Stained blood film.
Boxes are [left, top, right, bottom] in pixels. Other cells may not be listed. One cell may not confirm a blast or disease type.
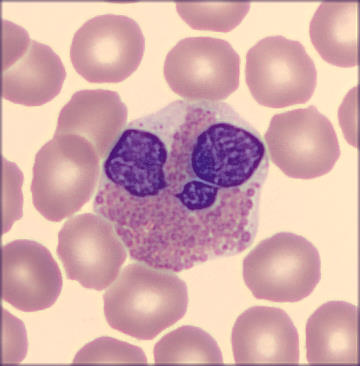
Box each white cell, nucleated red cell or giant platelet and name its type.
Eosinophil: [93, 97, 270, 273]